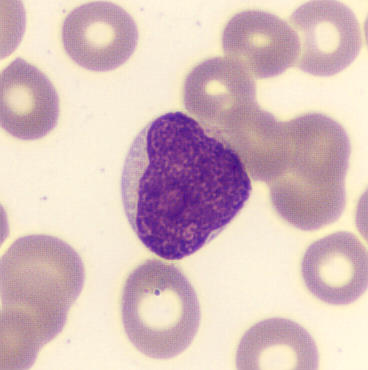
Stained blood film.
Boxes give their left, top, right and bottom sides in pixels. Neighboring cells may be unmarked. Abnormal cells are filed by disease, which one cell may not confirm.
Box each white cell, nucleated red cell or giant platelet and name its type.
Myeloblast: left=118, top=110, right=254, bottom=261